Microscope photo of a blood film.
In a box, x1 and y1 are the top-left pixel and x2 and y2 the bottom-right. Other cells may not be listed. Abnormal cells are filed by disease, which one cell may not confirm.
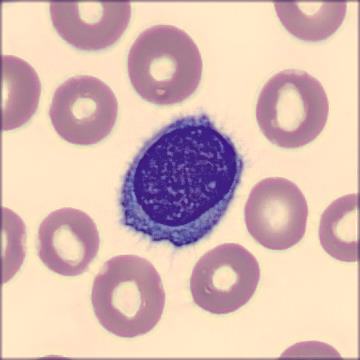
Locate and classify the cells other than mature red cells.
Mantle cell lymphoma cell: x1=116 y1=113 x2=246 y2=250